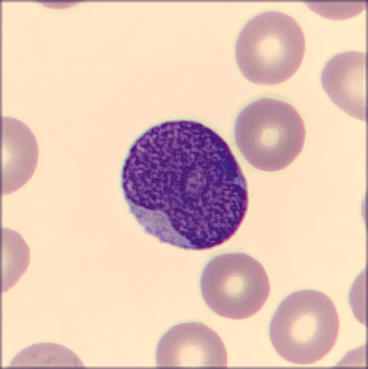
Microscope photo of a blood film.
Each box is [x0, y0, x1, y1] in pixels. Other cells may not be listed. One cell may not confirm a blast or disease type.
[118, 118, 251, 252]: myeloblast